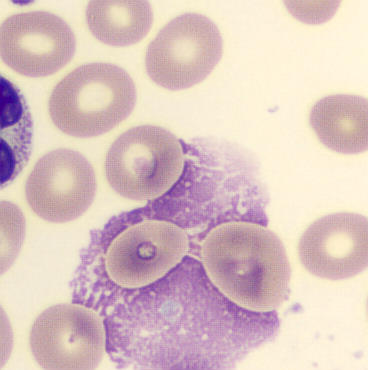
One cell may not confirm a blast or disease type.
Blood smear, cell morphology.
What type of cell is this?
This is a lysed cell.